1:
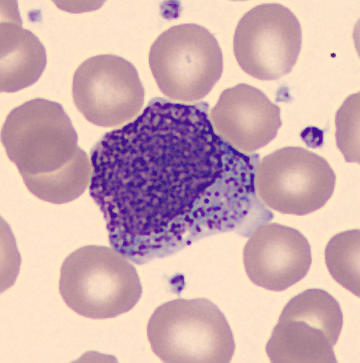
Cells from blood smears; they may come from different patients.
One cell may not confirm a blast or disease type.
Promyelocyte.
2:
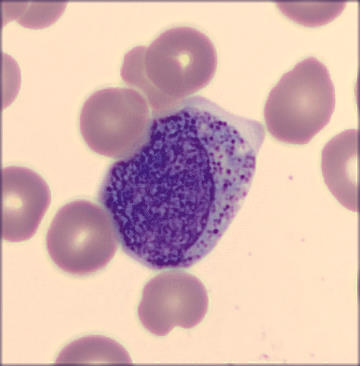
Myelocyte.
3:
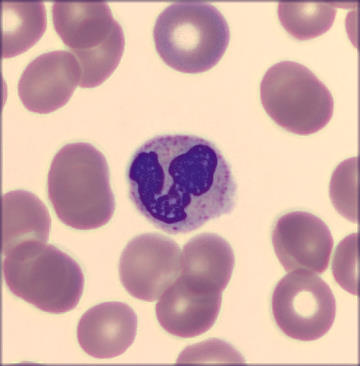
Neutrophil.
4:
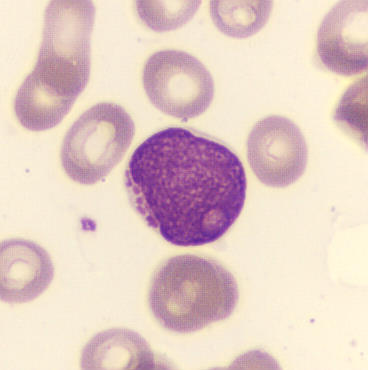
Lymphoblast.
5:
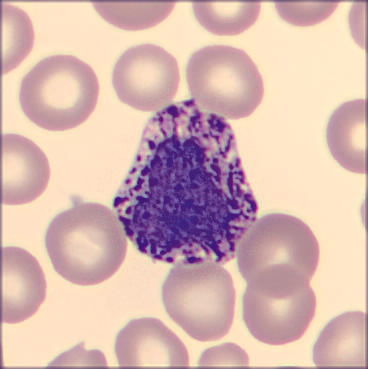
Basophil.
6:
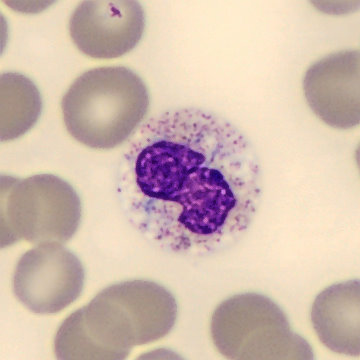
Neutrophil.